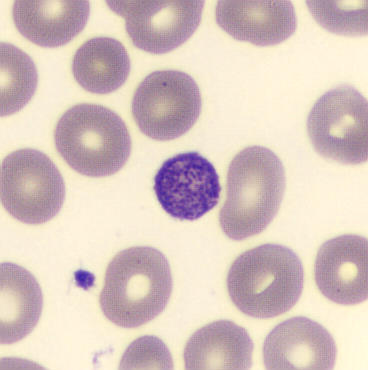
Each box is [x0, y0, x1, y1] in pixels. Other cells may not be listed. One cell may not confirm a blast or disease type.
Peripheral blood smear.
[153, 150, 222, 220]: giant platelet